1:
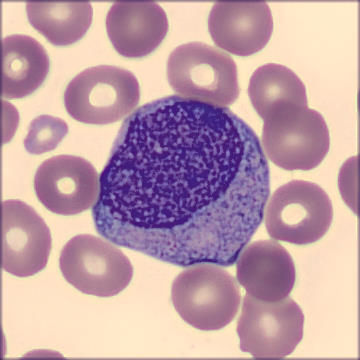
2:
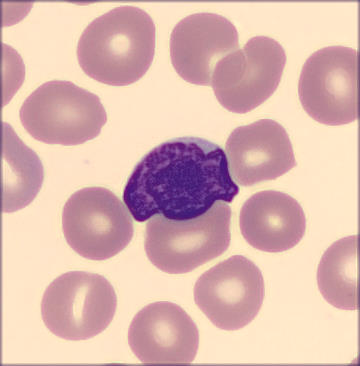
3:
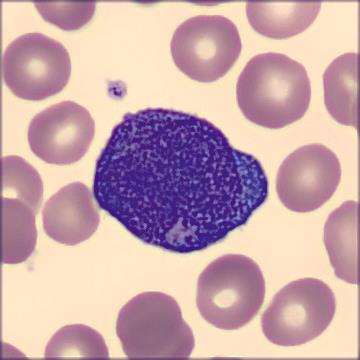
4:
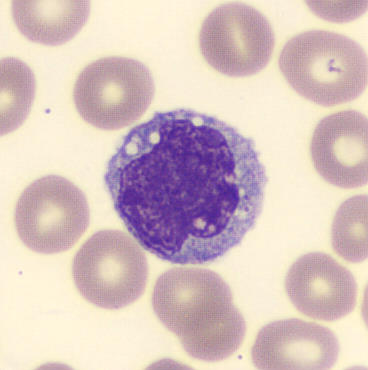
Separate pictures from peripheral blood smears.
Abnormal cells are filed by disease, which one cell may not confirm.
1: acute promyelocytic leukemia (AML-M3) cell
2: follicular lymphoma cell
3: acute promyelocytic leukemia (AML-M3) cell
4: monocyte